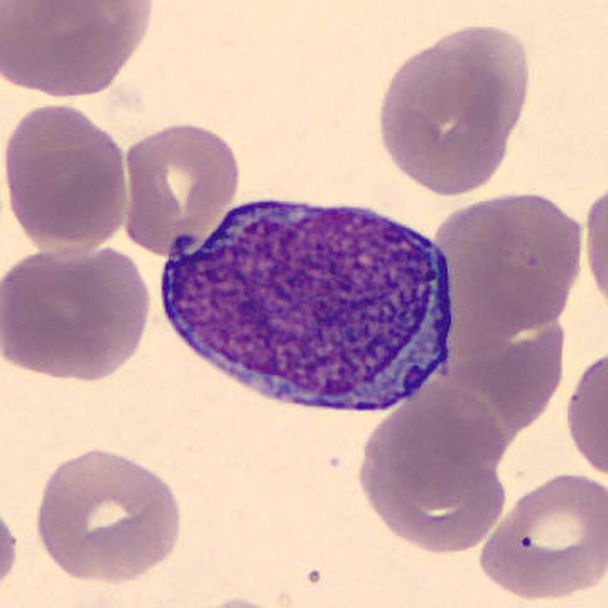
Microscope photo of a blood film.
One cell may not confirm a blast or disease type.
The cell is a myeloblast.